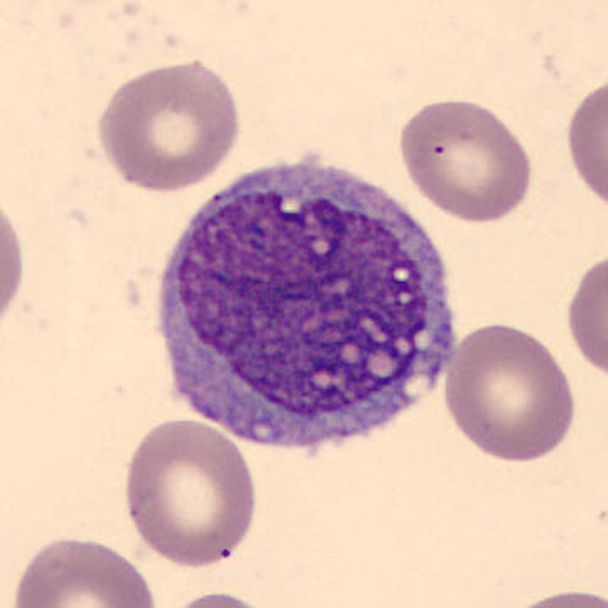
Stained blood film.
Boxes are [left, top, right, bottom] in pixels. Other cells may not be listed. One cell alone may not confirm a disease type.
[156, 154, 458, 450]: monocyte